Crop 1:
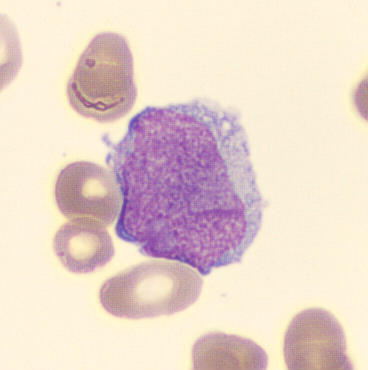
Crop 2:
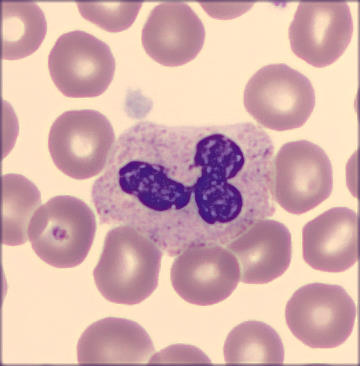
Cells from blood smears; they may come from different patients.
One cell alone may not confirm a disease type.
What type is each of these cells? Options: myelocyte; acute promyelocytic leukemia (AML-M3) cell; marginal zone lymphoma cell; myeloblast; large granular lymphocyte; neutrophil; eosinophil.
Crop 1: acute promyelocytic leukemia (AML-M3) cell
Crop 2: neutrophil